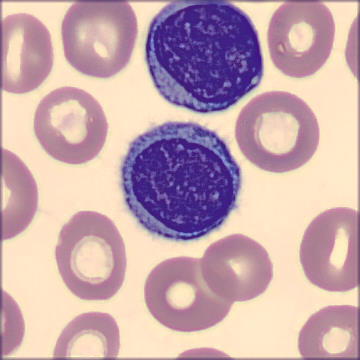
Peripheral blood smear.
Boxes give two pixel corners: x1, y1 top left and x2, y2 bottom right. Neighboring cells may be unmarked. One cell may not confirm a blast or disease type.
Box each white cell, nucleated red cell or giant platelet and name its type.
Mantle cell lymphoma cell: x1=118 y1=119 x2=244 y2=243
Mantle cell lymphoma cell: x1=144 y1=0 x2=263 y2=116